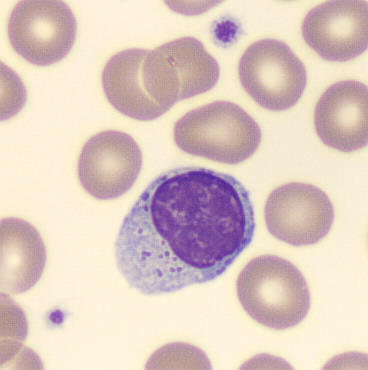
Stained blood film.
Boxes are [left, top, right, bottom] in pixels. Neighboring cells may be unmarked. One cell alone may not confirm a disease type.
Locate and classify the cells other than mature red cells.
Large granular lymphocyte: [113, 162, 258, 297]